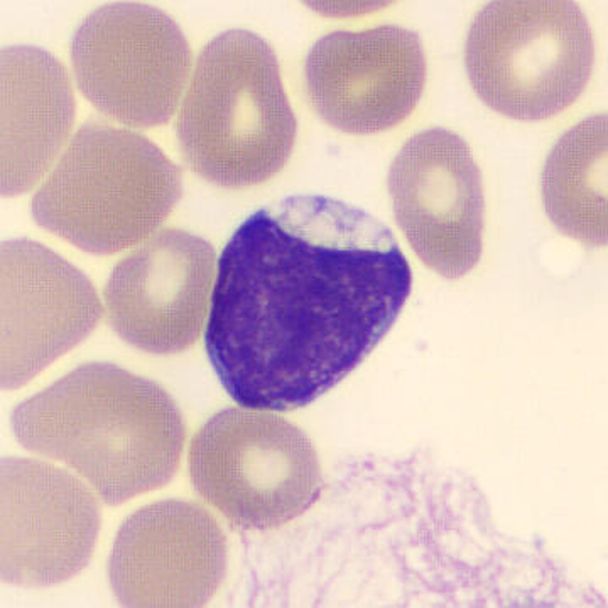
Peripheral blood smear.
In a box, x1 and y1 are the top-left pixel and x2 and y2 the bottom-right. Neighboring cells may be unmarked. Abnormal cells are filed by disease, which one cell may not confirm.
x1=202 y1=189 x2=415 y2=415: undifferentiated blast